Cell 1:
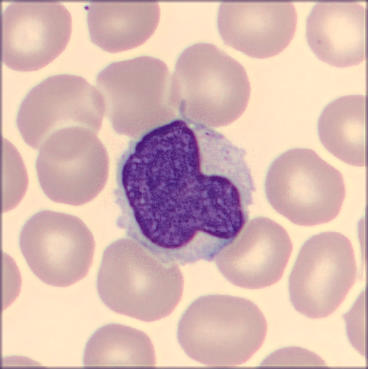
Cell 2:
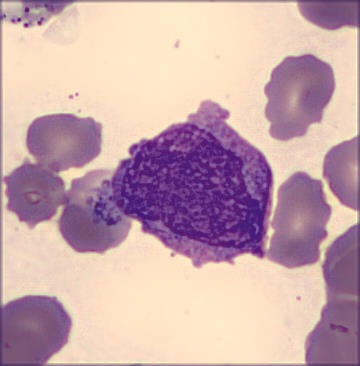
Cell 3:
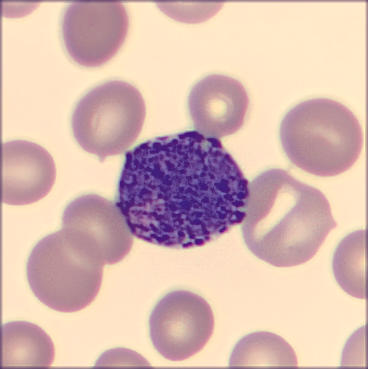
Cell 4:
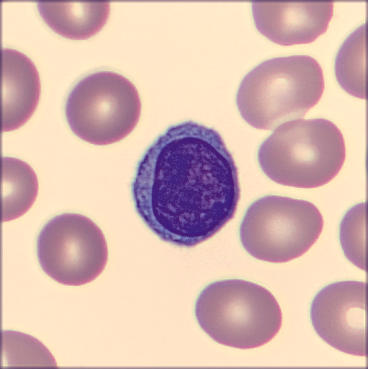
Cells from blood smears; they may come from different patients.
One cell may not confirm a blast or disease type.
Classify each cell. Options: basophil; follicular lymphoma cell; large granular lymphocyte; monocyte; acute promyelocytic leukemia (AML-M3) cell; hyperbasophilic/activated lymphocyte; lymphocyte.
Cell 1: large granular lymphocyte
Cell 2: acute promyelocytic leukemia (AML-M3) cell
Cell 3: basophil
Cell 4: lymphocyte